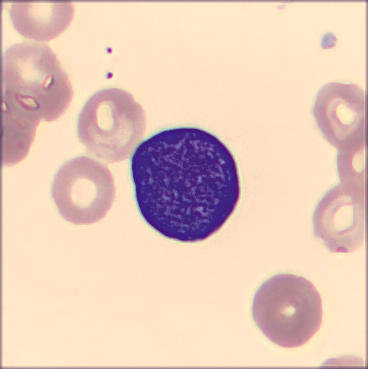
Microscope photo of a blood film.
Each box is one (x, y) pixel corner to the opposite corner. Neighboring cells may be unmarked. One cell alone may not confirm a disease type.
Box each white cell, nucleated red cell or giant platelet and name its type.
Lymphoblast: (129, 123) to (241, 243)